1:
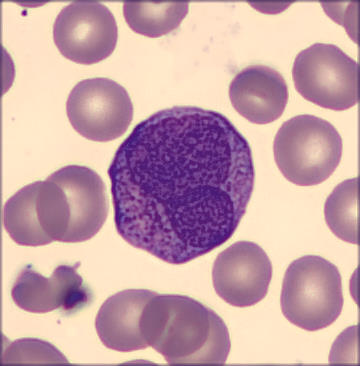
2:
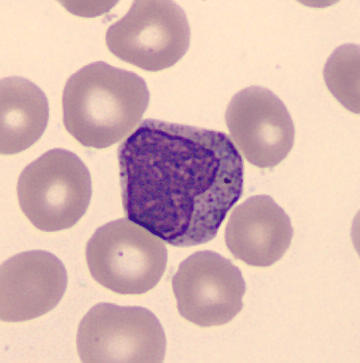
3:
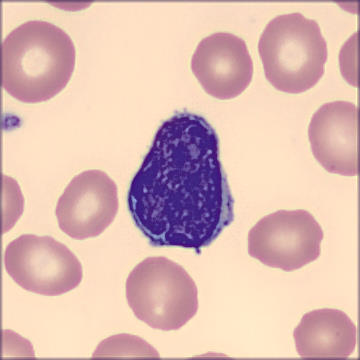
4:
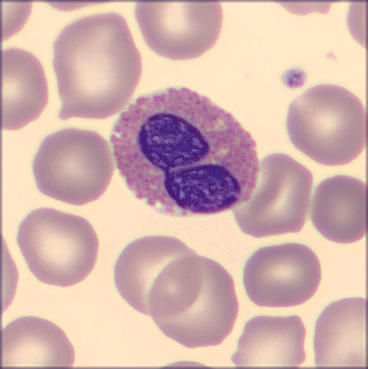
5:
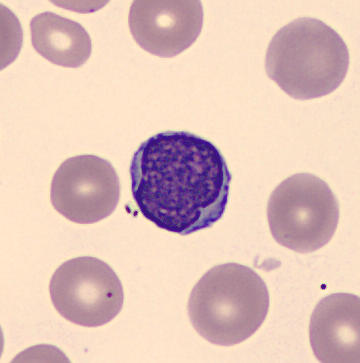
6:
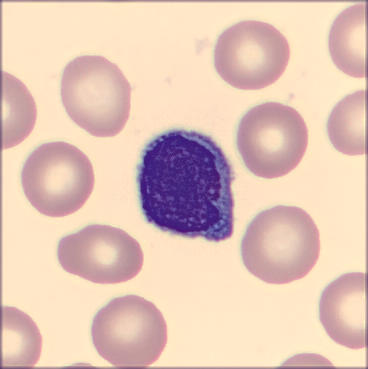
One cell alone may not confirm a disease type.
Separate pictures from peripheral blood smears.
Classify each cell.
1: acute promyelocytic leukemia (AML-M3) cell
2: metamyelocyte
3: undifferentiated blast
4: eosinophil
5: chronic lymphocytic leukemia cell
6: lymphocyte